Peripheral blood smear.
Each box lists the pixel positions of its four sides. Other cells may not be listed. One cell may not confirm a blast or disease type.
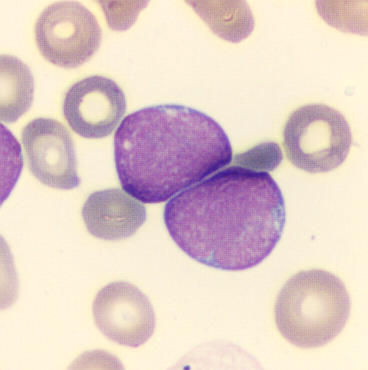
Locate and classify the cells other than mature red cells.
Lymphoblast: left=112, top=99, right=230, bottom=206
Lymphoblast: left=163, top=147, right=286, bottom=274